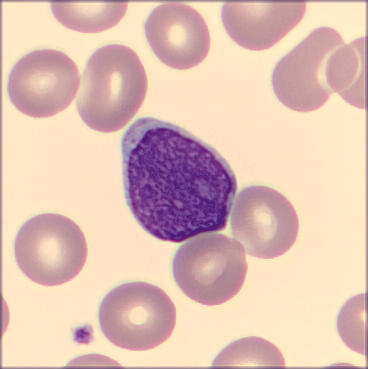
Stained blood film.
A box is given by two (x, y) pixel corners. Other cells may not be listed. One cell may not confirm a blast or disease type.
(119, 117)-(237, 243): lymphoblast